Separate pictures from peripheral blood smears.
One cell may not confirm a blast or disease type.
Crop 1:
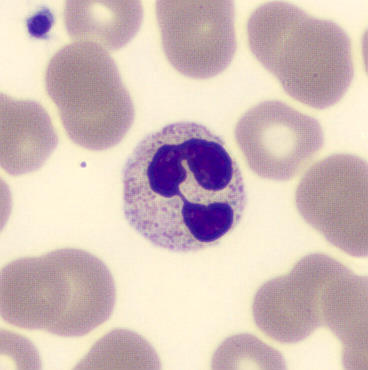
Neutrophil.
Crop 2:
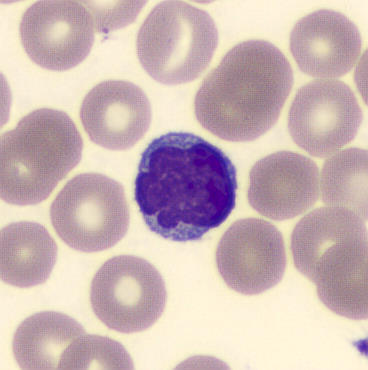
Lymphocyte.
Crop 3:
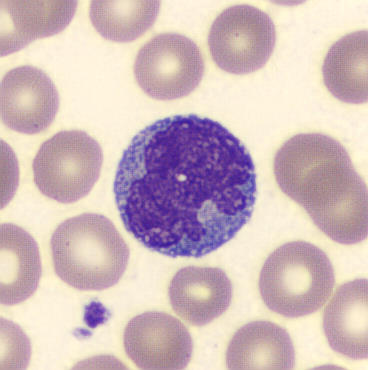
Monocyte.
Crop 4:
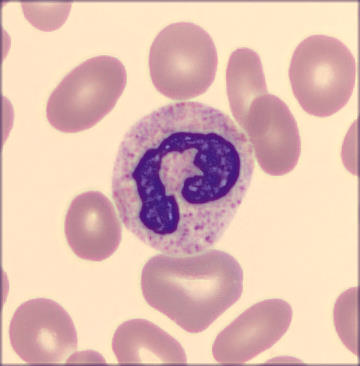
Neutrophil.